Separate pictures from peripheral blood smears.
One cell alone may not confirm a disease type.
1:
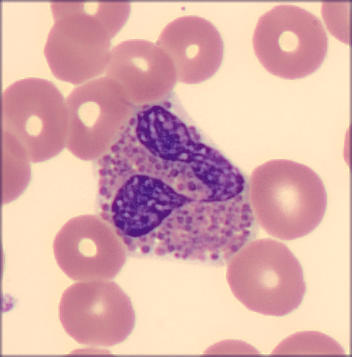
Eosinophil.
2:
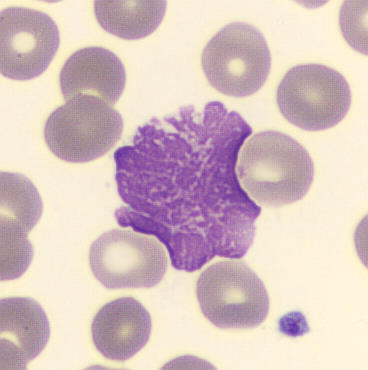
Lysed cell.
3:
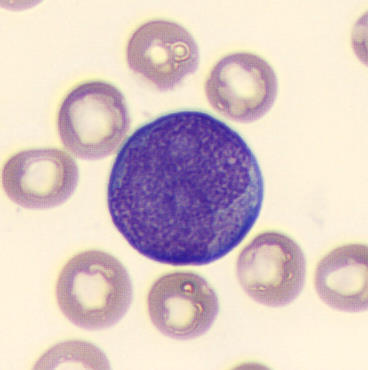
Acute promyelocytic leukemia (AML-M3) cell.
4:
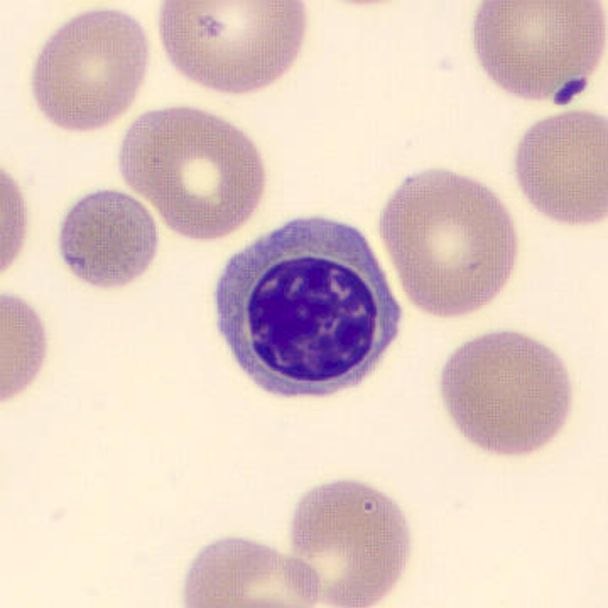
Erythroblast.